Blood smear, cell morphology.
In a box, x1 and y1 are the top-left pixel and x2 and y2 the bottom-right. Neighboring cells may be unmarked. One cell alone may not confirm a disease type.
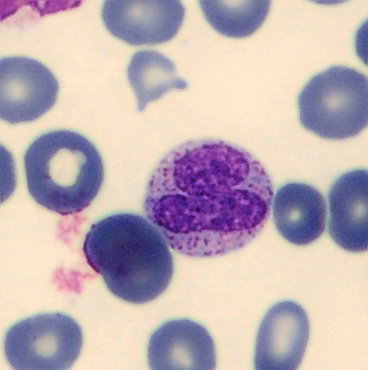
Neutrophil: x1=142 y1=135 x2=274 y2=259